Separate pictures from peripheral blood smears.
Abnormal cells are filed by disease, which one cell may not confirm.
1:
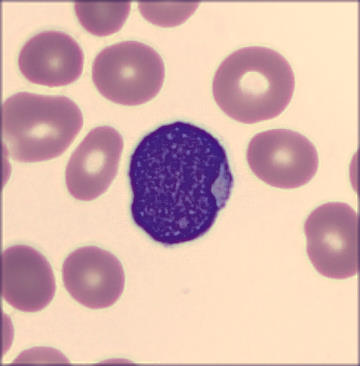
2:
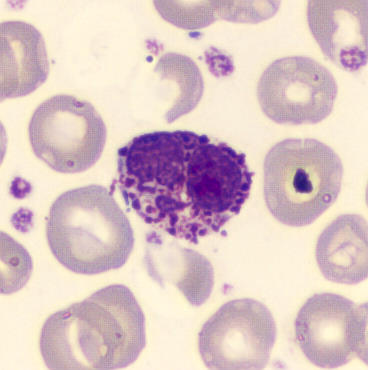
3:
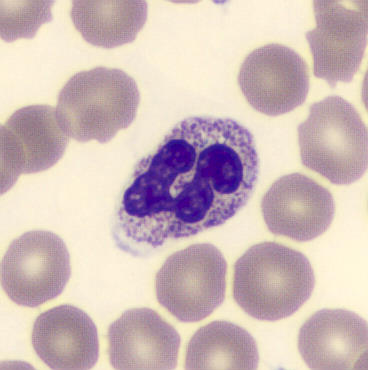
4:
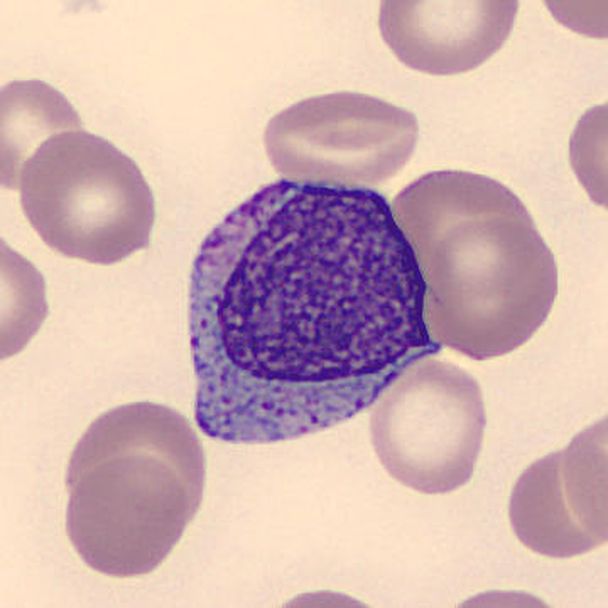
1: lymphoblast
2: basophil
3: neutrophil
4: myelocyte